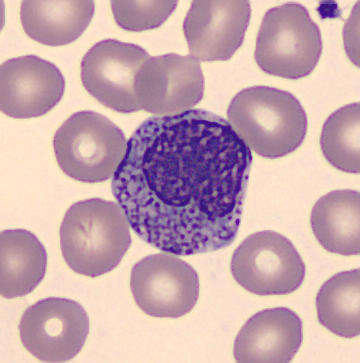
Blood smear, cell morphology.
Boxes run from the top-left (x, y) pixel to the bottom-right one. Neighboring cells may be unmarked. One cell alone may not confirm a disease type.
(111, 104) to (253, 256): metamyelocyte